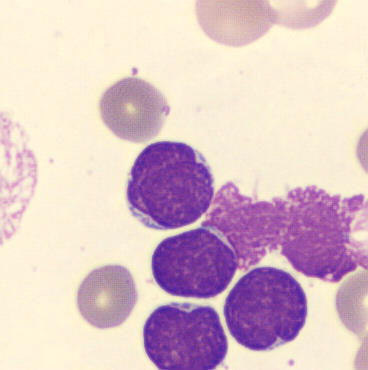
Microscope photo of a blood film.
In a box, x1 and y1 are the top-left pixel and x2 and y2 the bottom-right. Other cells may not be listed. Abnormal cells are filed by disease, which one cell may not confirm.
5 cells are marked: follicular lymphoma cell (4) and lysed cell (1).
x1=125 y1=137 x2=215 y2=233: follicular lymphoma cell
x1=134 y1=239 x2=243 y2=290: follicular lymphoma cell
x1=140 y1=300 x2=229 y2=369: follicular lymphoma cell
x1=224 y1=265 x2=297 y2=347: follicular lymphoma cell
x1=238 y1=181 x2=354 y2=260: lysed cell